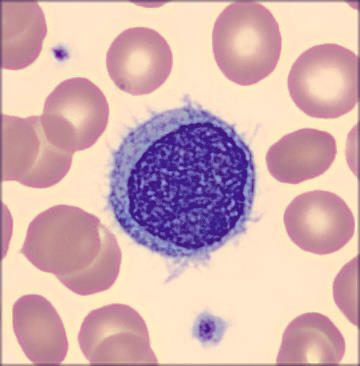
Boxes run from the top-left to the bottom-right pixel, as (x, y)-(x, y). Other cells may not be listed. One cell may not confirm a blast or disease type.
Stained blood film.
Marginal zone lymphoma cell: (104, 101)-(258, 274)